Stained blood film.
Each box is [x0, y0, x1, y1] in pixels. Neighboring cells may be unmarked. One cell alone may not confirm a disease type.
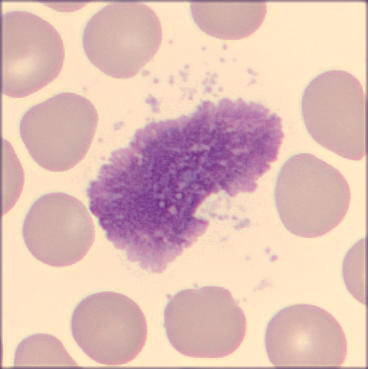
Lysed cell: [87, 103, 279, 275]